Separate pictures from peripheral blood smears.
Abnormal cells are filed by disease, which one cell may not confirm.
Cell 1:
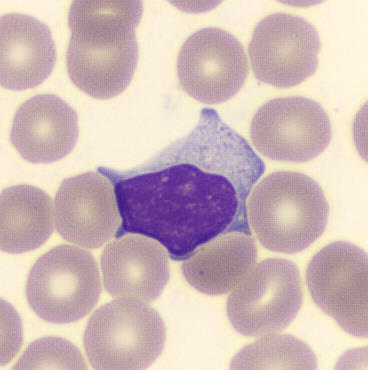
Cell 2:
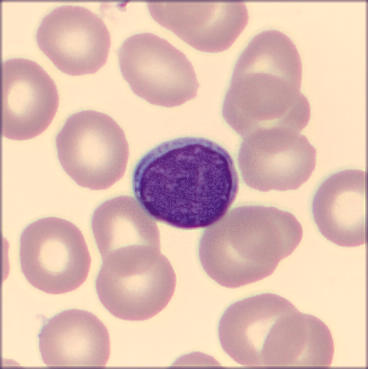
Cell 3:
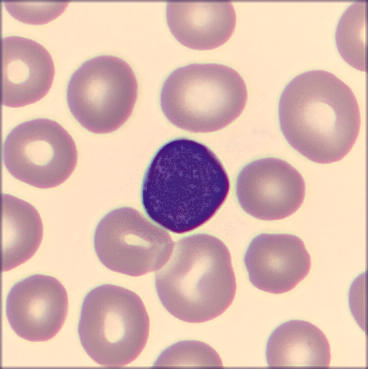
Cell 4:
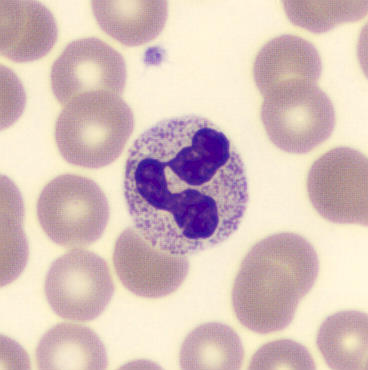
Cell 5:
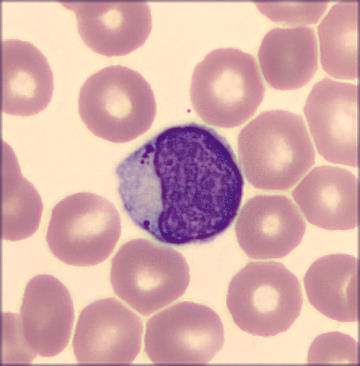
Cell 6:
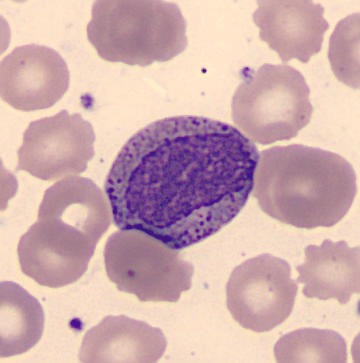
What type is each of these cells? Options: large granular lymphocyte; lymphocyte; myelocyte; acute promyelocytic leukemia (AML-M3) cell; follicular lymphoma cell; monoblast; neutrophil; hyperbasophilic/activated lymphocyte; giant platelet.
Cell 1: hyperbasophilic/activated lymphocyte
Cell 2: lymphocyte
Cell 3: follicular lymphoma cell
Cell 4: neutrophil
Cell 5: large granular lymphocyte
Cell 6: myelocyte or large granular lymphocyte (labeled differently on repeated readings)